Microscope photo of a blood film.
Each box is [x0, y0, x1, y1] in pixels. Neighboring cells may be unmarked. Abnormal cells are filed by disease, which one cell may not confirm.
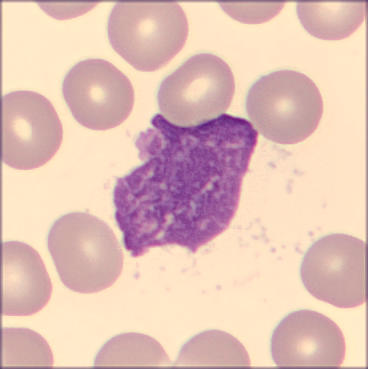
Lysed cell: [110, 110, 257, 257]